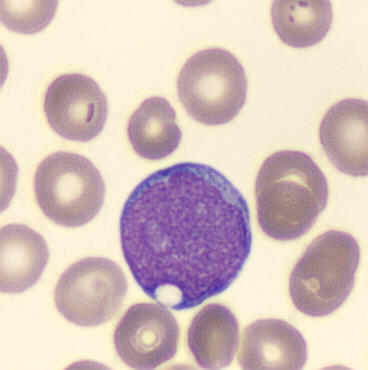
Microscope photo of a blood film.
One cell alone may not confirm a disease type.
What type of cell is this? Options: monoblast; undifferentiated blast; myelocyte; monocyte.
The cell is an undifferentiated blast.